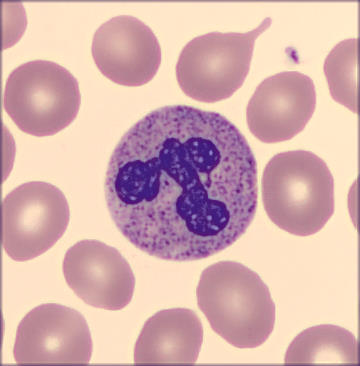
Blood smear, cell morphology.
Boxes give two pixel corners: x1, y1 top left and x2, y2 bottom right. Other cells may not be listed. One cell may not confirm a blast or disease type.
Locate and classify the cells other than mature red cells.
Neutrophil: x1=103 y1=104 x2=259 y2=263